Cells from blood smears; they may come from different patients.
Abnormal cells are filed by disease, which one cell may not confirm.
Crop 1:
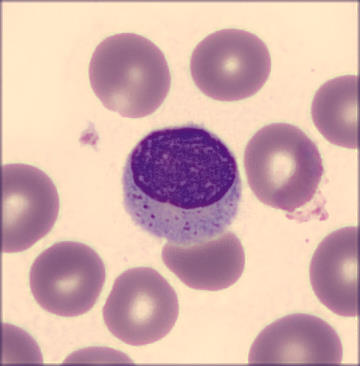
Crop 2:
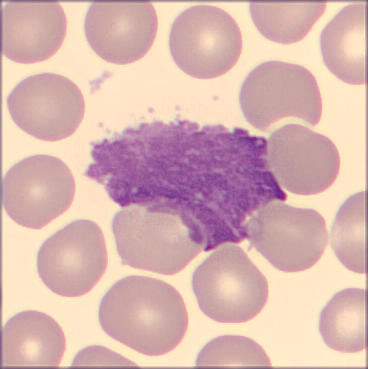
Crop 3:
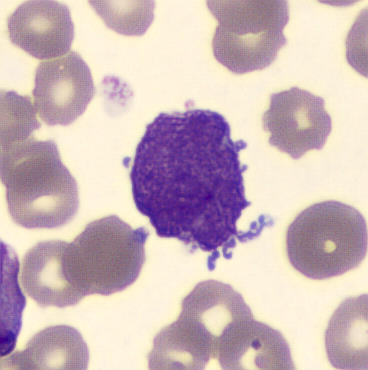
Crop 1: large granular lymphocyte
Crop 2: lysed cell
Crop 3: acute promyelocytic leukemia (AML-M3) cell